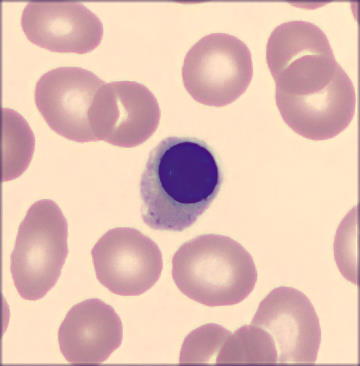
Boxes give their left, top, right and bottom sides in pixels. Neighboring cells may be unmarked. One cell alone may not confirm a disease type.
Blood smear, cell morphology.
left=137, top=133, right=222, bottom=230: erythroblast